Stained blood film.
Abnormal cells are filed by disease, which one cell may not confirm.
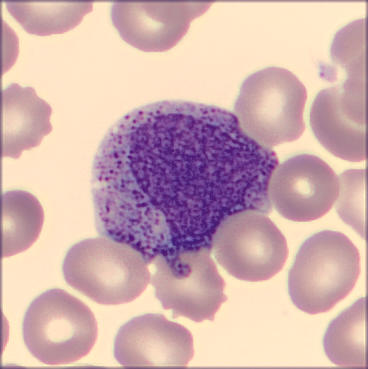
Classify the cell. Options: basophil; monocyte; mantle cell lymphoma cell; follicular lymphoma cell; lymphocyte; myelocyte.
This is a myelocyte.